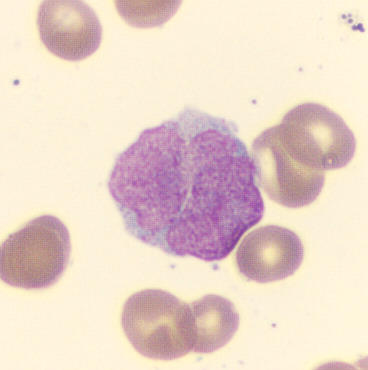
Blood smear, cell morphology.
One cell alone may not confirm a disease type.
Acute promyelocytic leukemia (AML-M3) cell.